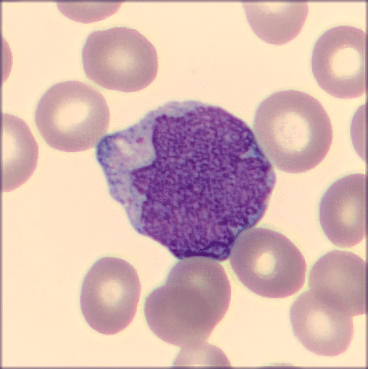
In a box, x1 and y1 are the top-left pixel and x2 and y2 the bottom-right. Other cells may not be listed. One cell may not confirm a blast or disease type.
Peripheral blood smear.
Acute promyelocytic leukemia (AML-M3) cell: x1=96 y1=98 x2=276 y2=263